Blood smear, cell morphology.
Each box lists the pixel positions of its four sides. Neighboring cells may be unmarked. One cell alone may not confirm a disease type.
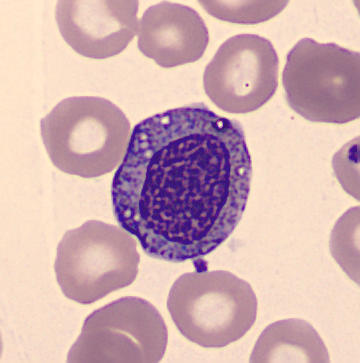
Myelocyte: left=110, top=103, right=253, bottom=264